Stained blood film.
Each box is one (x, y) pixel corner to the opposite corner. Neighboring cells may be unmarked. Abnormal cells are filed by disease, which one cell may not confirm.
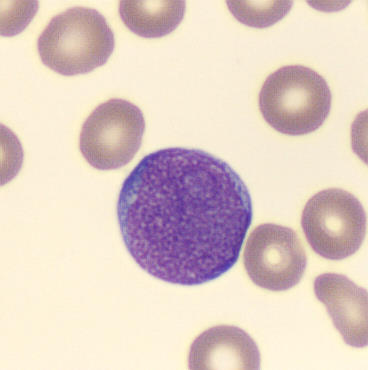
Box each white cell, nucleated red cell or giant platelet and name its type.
Undifferentiated blast: (114, 143) to (254, 287)